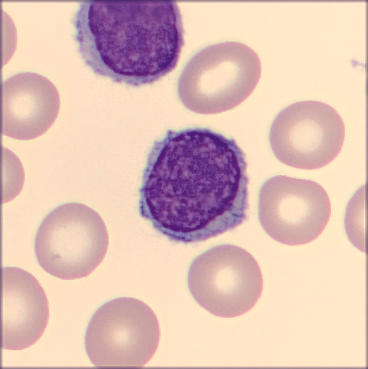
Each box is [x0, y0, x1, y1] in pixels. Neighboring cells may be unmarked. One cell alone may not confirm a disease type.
Stained blood film.
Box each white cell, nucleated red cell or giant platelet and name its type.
Marginal zone lymphoma cell: [42, 0, 207, 75]
Marginal zone lymphoma cell: [136, 124, 250, 245]